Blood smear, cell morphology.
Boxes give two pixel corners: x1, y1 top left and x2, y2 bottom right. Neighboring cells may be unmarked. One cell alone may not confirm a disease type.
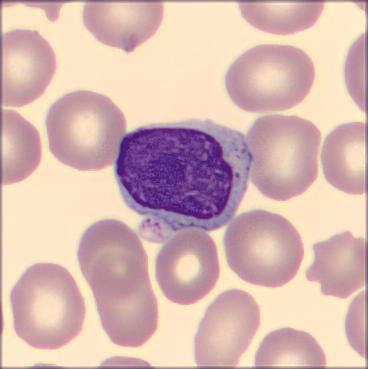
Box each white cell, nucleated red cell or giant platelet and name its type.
Large granular lymphocyte: x1=112 y1=116 x2=250 y2=239